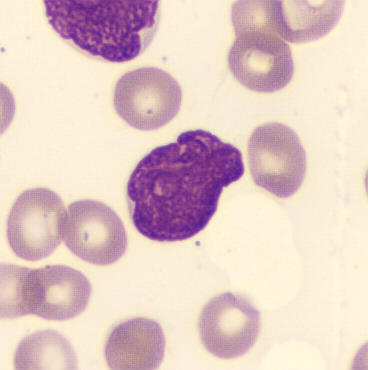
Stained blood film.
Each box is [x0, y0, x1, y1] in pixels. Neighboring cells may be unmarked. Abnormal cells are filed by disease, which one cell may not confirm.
[124, 126, 244, 244]: lymphoblast